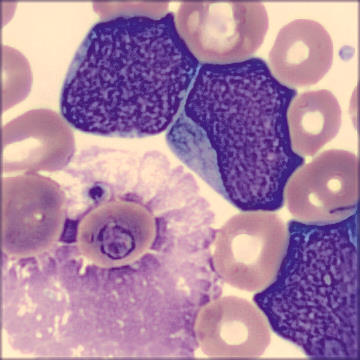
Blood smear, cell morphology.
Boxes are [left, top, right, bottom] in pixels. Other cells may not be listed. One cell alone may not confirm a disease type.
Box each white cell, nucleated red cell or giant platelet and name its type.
Undifferentiated blast: [59, 5, 198, 141]
Undifferentiated blast: [166, 55, 306, 213]
Undifferentiated blast: [254, 208, 349, 360]
3 cells are marked: undifferentiated blast (3).